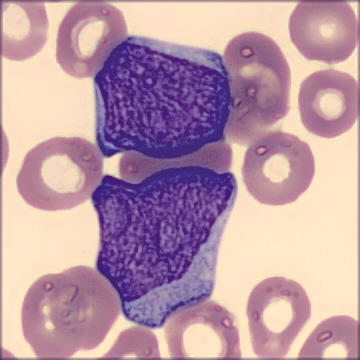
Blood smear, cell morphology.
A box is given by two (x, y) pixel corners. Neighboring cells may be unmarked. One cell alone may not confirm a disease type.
(90, 147)-(239, 329): undifferentiated blast
(92, 33)-(234, 161): undifferentiated blast